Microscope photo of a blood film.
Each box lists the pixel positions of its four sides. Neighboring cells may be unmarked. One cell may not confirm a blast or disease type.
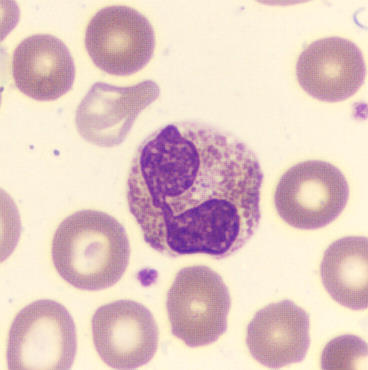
Eosinophil: left=124, top=118, right=264, bottom=262